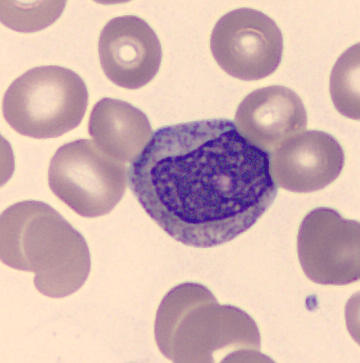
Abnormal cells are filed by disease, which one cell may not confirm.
Stained blood film.
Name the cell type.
Myelocyte.